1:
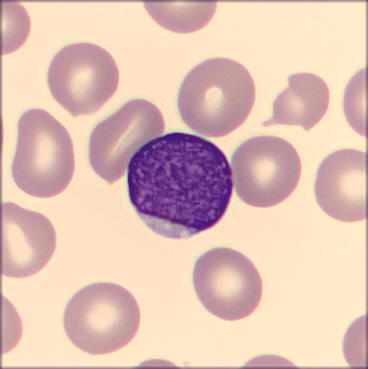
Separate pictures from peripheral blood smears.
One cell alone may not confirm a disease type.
Lymphoblast.
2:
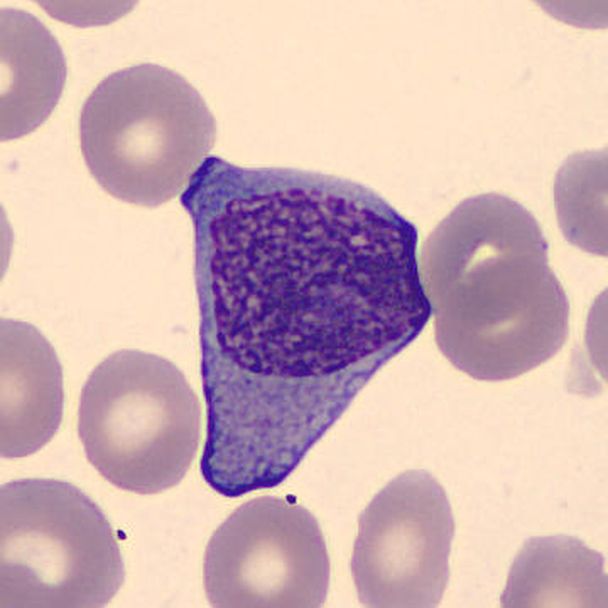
Myeloblast.
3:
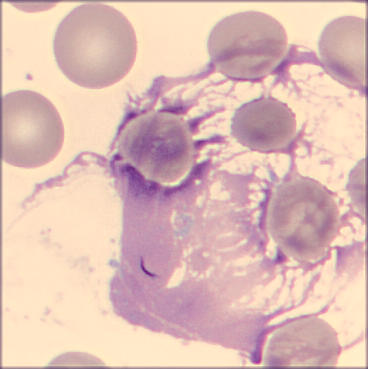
Lysed cell.
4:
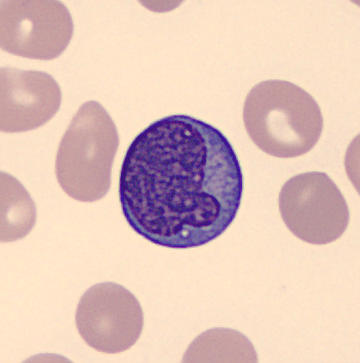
Hyperbasophilic/activated lymphocyte.
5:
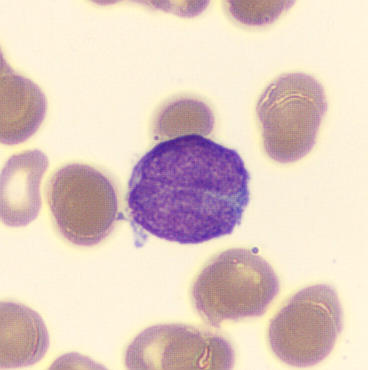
Acute promyelocytic leukemia (AML-M3) cell.
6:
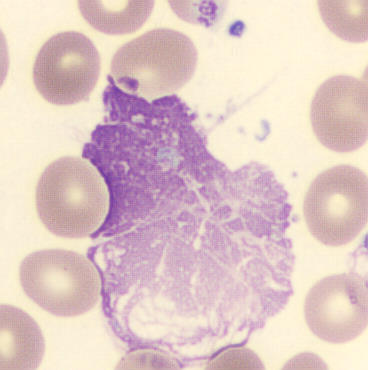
Lysed cell.